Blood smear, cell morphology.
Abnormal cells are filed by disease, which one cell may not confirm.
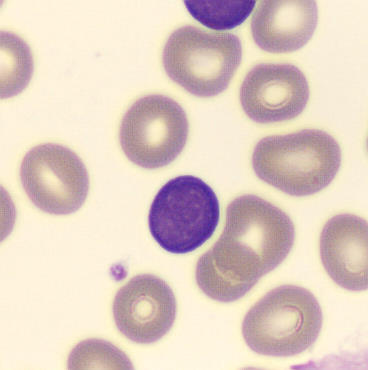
Cell type: follicular lymphoma cell.